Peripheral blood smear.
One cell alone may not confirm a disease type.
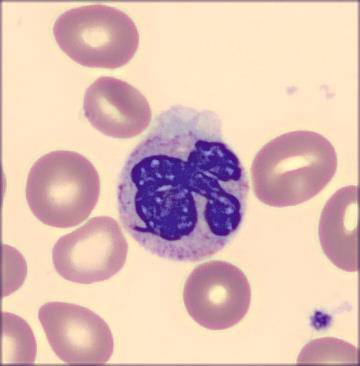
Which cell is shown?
Neutrophil.